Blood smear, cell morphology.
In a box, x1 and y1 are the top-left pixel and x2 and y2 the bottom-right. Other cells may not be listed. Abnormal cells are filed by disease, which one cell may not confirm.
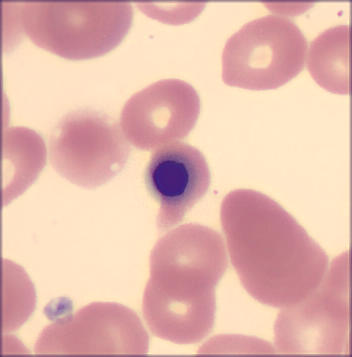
Erythroblast: x1=145 y1=142 x2=210 y2=226